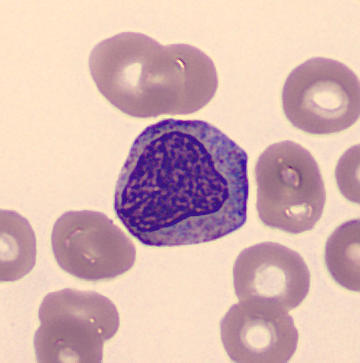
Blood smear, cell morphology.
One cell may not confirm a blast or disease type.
The cell is a myelocyte.